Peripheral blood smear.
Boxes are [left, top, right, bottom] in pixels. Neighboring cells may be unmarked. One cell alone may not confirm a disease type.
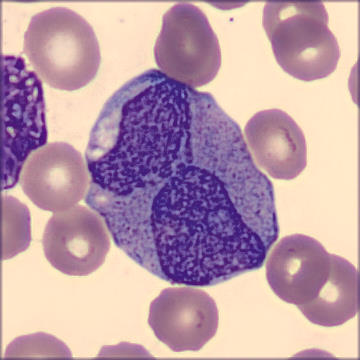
[81, 62, 279, 289]: acute promyelocytic leukemia (AML-M3) cell